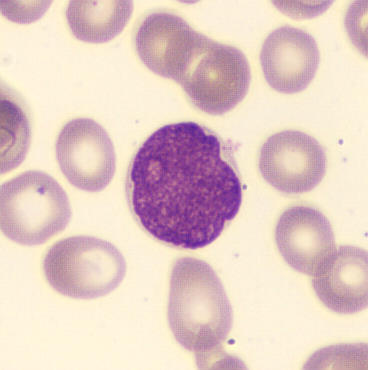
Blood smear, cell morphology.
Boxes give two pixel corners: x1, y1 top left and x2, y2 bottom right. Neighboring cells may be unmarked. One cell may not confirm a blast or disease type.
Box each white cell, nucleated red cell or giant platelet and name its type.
Lymphoblast: x1=124 y1=119 x2=245 y2=250